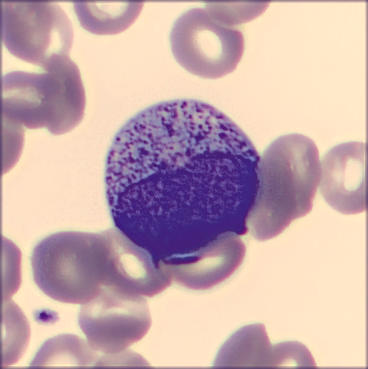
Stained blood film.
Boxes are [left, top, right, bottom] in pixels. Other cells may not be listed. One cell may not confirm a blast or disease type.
Myelocyte: [99, 95, 261, 290]